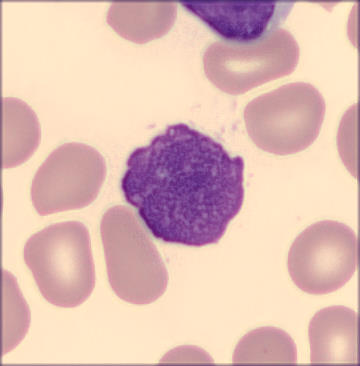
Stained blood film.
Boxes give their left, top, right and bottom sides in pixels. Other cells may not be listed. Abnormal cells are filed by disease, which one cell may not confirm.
Lysed cell: left=119, top=121, right=246, bottom=248